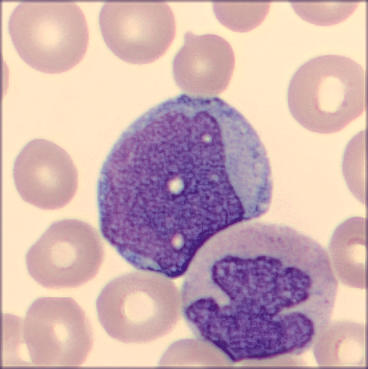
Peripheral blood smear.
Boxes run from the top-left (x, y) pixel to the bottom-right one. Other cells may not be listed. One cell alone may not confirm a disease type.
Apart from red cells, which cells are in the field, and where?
Monoblast: (94, 91) to (269, 281)
Neutrophil: (197, 205) to (325, 364)